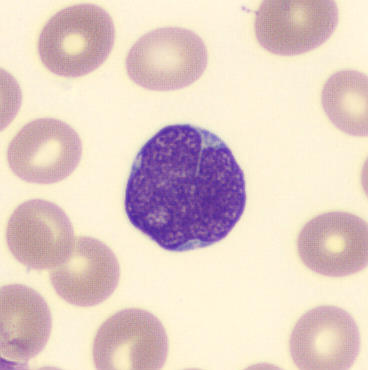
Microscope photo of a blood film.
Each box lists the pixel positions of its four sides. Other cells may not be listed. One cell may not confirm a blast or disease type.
Mantle cell lymphoma cell: left=121, top=120, right=250, bottom=254